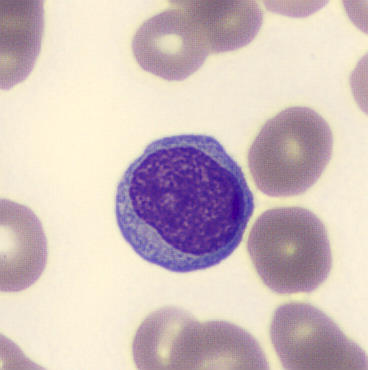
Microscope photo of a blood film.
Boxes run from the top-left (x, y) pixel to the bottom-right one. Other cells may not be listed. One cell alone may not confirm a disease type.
Undifferentiated blast: (113, 129) to (255, 278)